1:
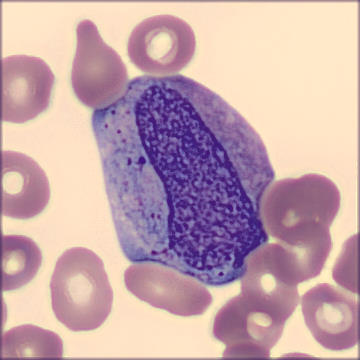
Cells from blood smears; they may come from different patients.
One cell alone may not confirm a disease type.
Acute promyelocytic leukemia (AML-M3) cell.
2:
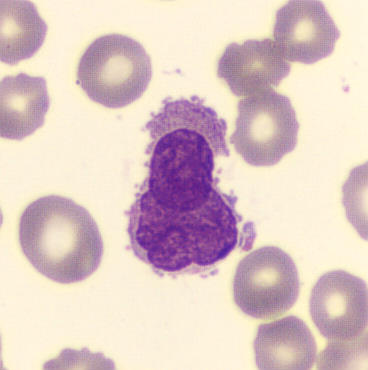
Acute promyelocytic leukemia (AML-M3) cell.